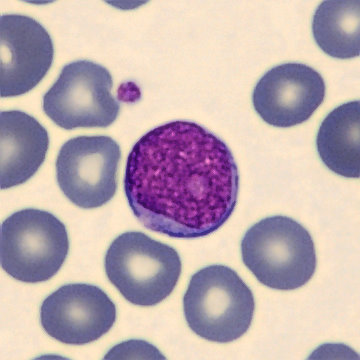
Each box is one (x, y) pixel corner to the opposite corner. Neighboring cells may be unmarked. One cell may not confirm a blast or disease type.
Stained blood film.
(122, 117) to (243, 241): undifferentiated blast